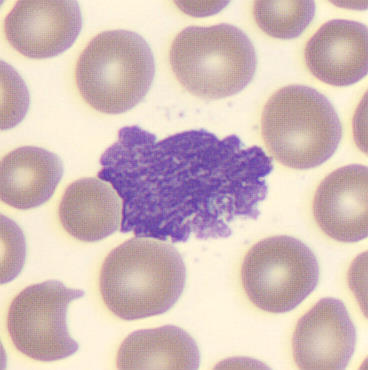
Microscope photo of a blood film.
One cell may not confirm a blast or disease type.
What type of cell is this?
Lysed cell.